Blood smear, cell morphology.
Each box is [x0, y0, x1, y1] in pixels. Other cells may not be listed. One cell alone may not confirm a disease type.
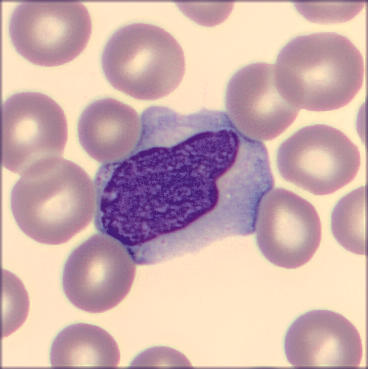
Hyperbasophilic/activated lymphocyte: [91, 107, 271, 266]